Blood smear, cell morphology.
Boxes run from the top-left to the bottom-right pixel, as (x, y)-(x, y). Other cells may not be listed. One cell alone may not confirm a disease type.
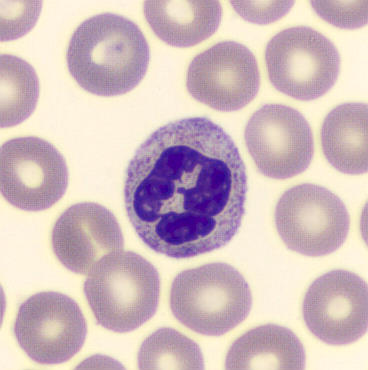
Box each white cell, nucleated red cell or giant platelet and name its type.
Neutrophil: (122, 115)-(251, 262)